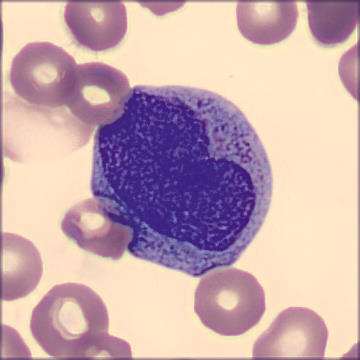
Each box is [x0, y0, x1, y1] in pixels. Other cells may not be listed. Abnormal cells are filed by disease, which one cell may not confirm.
Peripheral blood smear.
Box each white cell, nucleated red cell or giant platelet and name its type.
Acute promyelocytic leukemia (AML-M3) cell: [92, 84, 271, 279]